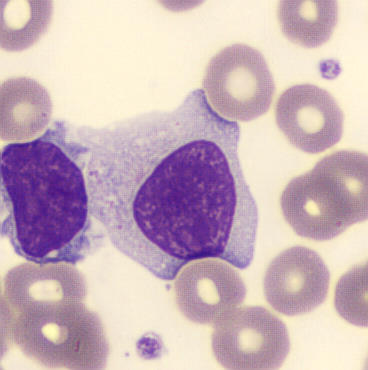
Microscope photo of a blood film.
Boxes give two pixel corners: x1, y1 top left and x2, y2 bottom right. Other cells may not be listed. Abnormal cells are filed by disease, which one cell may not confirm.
Lymphocyte: x1=1 y1=118 x2=88 y2=291
Hyperbasophilic/activated lymphocyte: x1=88 y1=89 x2=260 y2=281